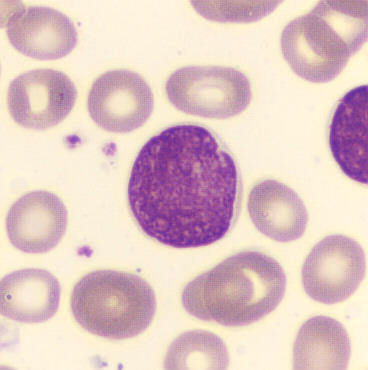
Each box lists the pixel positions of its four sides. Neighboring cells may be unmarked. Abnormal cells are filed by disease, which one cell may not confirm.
Blood smear, cell morphology.
left=125, top=121, right=245, bottom=252: lymphoblast